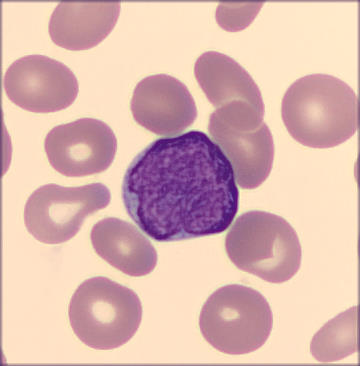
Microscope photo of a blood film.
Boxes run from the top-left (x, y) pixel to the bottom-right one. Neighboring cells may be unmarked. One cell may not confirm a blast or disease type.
(122, 130) to (238, 243): lymphoblast